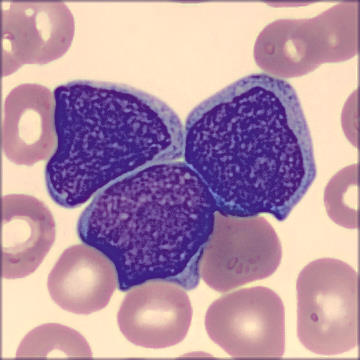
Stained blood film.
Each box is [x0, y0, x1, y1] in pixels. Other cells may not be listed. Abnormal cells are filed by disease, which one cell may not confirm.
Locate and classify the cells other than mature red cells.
3 cells are marked: undifferentiated blast (3).
Undifferentiated blast: [42, 78, 200, 280]
Undifferentiated blast: [67, 167, 202, 290]
Undifferentiated blast: [182, 73, 318, 222]